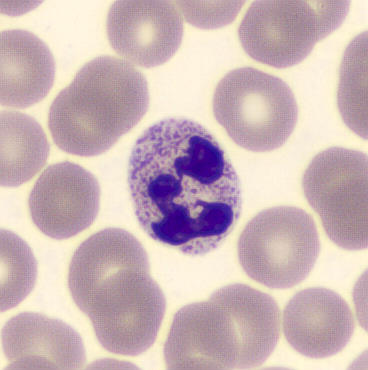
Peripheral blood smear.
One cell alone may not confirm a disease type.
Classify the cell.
Neutrophil.